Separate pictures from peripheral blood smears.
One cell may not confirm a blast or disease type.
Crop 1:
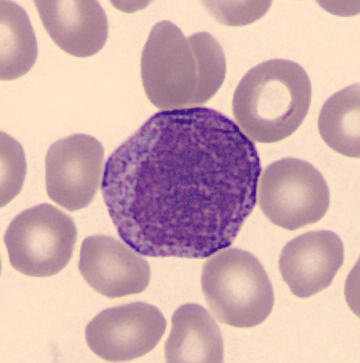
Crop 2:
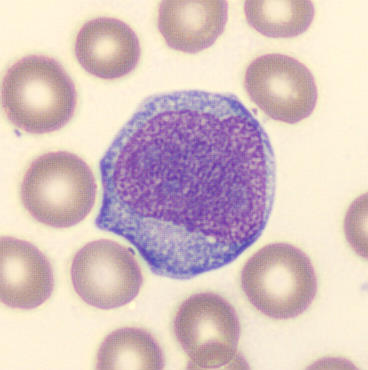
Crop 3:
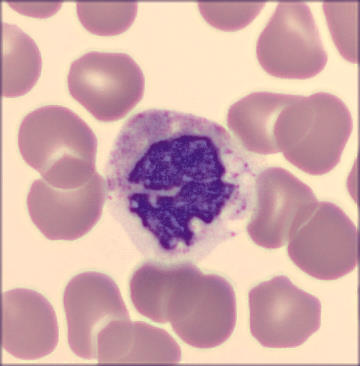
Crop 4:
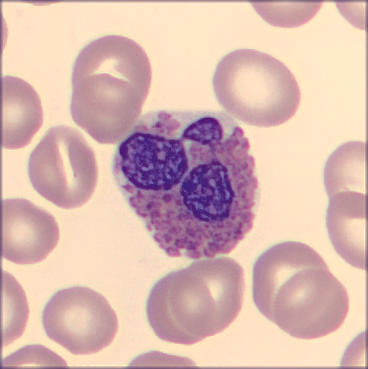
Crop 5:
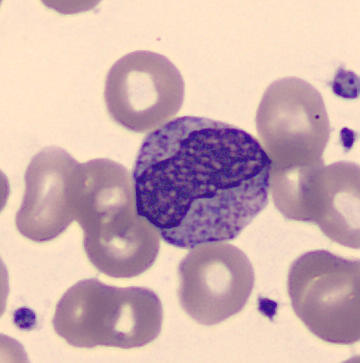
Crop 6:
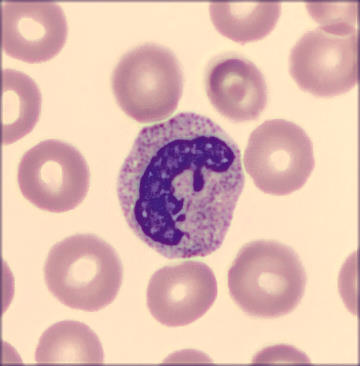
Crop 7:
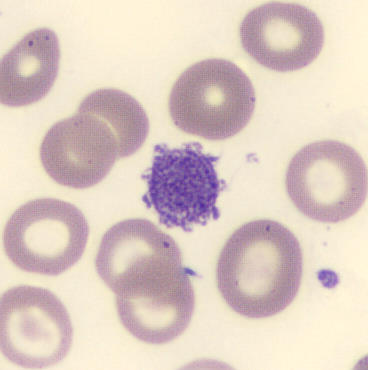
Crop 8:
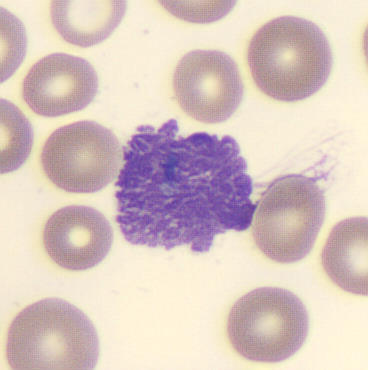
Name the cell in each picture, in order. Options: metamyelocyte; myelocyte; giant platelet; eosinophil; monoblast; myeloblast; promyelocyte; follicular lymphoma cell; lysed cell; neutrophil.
Crop 1: promyelocyte
Crop 2: monoblast
Crop 3: neutrophil
Crop 4: eosinophil
Crop 5: metamyelocyte
Crop 6: neutrophil
Crop 7: giant platelet
Crop 8: lysed cell